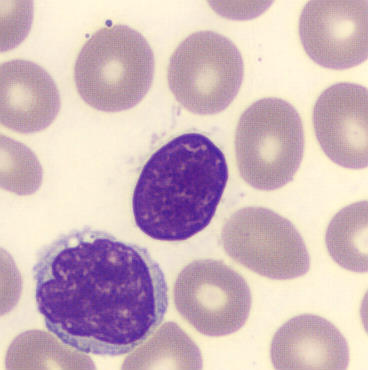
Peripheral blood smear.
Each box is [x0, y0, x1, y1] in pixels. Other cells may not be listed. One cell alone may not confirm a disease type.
Lysed cell: [131, 129, 229, 243]